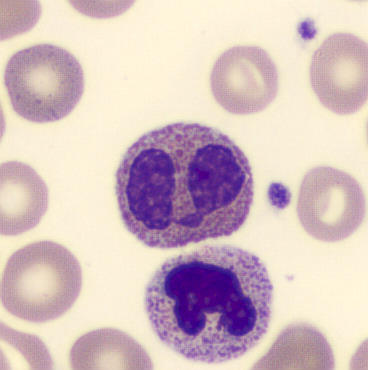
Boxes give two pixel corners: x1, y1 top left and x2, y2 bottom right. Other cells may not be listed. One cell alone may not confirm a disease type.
Blood smear, cell morphology.
Eosinophil: x1=114 y1=118 x2=256 y2=251